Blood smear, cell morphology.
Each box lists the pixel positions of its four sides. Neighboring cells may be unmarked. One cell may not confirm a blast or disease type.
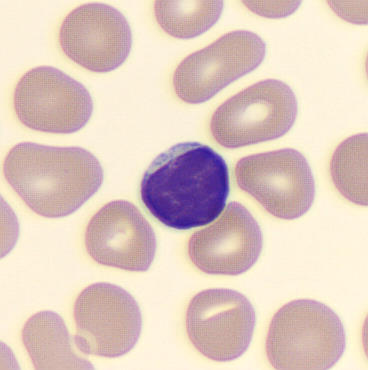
Chronic lymphocytic leukemia cell: left=137, top=137, right=230, bottom=230